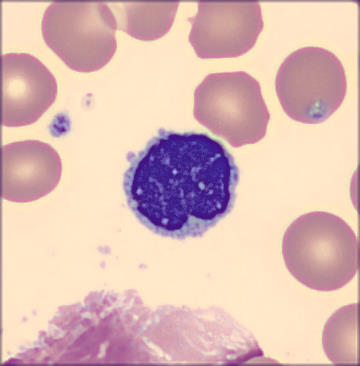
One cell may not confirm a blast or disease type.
Microscope photo of a blood film.
This is a follicular lymphoma cell.